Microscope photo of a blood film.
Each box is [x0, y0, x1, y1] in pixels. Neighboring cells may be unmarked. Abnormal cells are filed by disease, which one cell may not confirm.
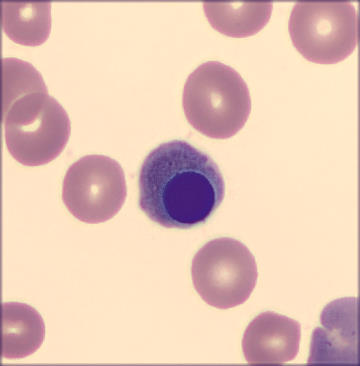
[136, 138, 226, 228]: erythroblast